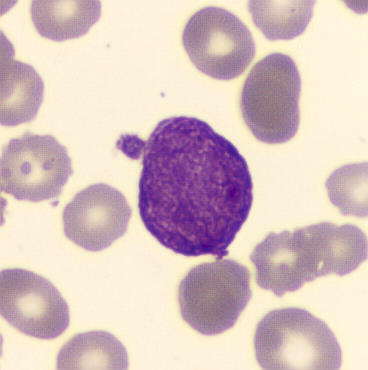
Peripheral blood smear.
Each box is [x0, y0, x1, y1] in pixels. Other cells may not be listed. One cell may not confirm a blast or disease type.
[135, 114, 256, 261]: acute promyelocytic leukemia (AML-M3) cell